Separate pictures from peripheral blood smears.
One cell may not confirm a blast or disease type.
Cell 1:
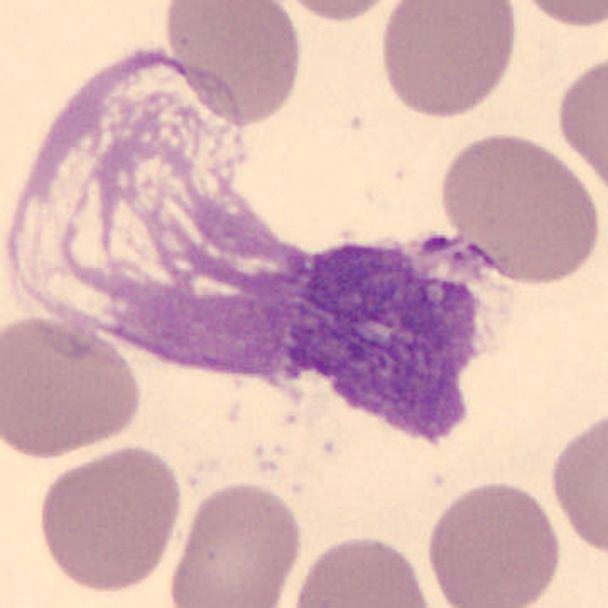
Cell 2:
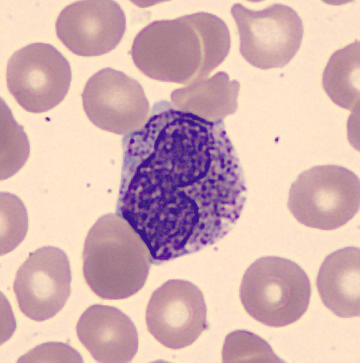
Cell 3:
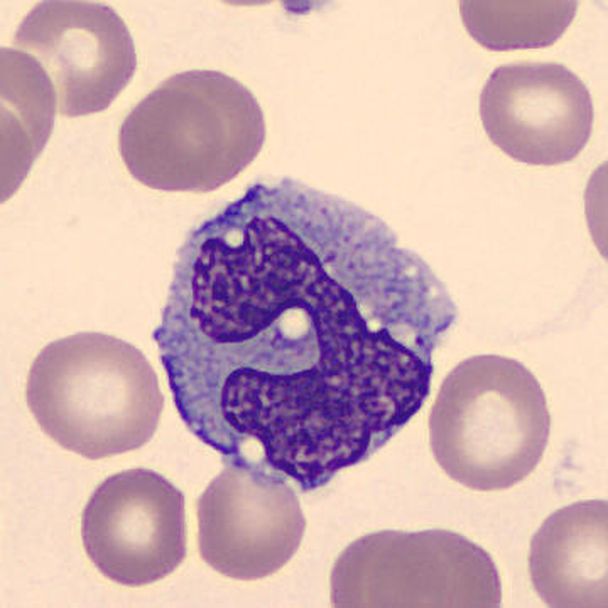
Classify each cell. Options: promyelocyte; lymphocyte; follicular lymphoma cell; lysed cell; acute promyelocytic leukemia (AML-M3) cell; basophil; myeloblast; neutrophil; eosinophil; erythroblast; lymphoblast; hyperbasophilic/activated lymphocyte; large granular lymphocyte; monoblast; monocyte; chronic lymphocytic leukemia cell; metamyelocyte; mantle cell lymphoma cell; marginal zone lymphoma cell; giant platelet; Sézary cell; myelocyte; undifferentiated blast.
Cell 1: lysed cell
Cell 2: metamyelocyte
Cell 3: monocyte